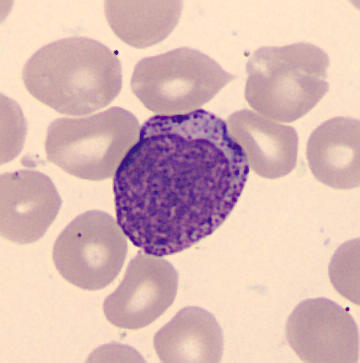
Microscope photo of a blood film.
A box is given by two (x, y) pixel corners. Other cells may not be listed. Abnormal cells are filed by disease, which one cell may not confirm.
(111, 107)-(251, 257): myelocyte